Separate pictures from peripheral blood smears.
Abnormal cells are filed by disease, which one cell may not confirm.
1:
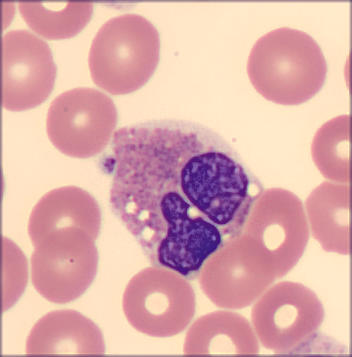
Eosinophil.
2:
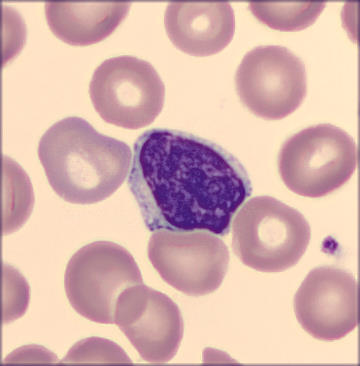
Chronic lymphocytic leukemia cell.
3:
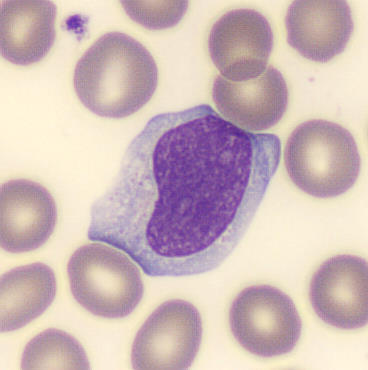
Hyperbasophilic/activated lymphocyte.